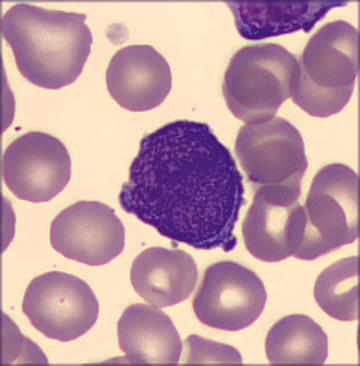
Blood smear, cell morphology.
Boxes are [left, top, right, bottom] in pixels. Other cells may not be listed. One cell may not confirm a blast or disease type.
Acute promyelocytic leukemia (AML-M3) cell: [118, 119, 246, 251]